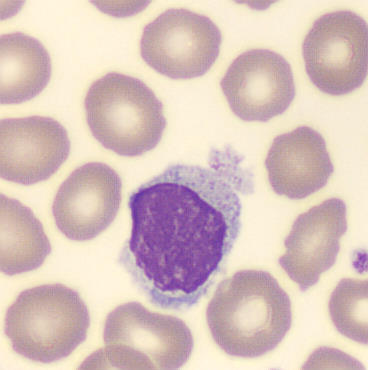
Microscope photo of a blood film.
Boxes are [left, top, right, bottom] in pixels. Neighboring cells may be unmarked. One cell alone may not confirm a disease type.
Large granular lymphocyte: [119, 158, 243, 311]